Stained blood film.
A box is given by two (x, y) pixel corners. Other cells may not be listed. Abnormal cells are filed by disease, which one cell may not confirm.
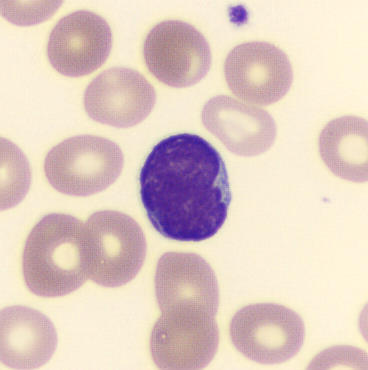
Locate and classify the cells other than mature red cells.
Mantle cell lymphoma cell: (136, 129)-(233, 242)